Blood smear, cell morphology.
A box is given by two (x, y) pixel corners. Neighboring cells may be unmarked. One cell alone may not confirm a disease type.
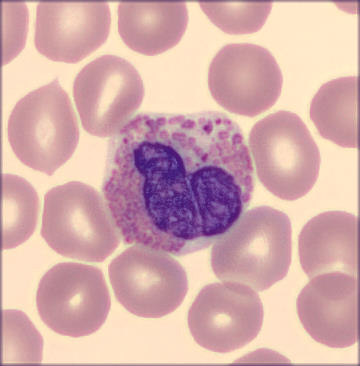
(100, 108)-(254, 256): eosinophil